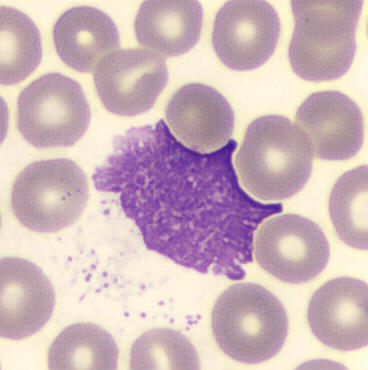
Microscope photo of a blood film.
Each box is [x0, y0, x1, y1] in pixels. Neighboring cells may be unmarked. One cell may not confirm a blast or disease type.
[90, 119, 270, 278]: lysed cell